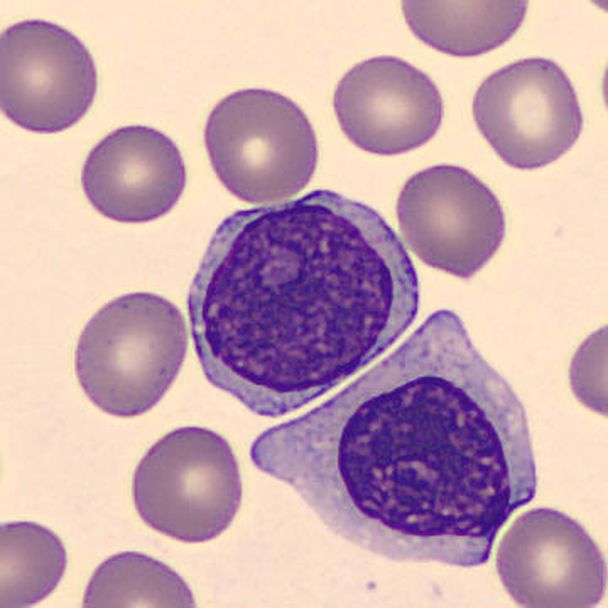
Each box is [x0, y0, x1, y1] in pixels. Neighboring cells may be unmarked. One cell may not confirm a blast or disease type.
Microscope photo of a blood film.
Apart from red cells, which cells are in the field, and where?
Marginal zone lymphoma cell: [187, 190, 423, 421]
Marginal zone lymphoma cell: [253, 311, 541, 570]